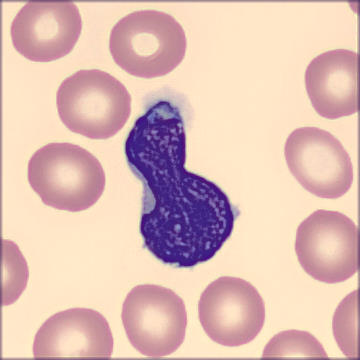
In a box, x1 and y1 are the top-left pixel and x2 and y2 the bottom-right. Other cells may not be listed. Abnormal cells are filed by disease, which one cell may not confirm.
Stained blood film.
Undifferentiated blast: x1=126 y1=93 x2=237 y2=274